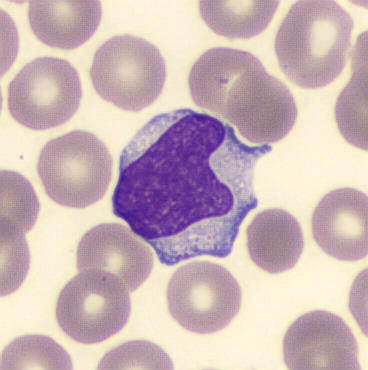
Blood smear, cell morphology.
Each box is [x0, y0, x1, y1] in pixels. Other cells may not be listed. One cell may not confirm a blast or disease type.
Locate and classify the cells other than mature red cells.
Hyperbasophilic/activated lymphocyte: [111, 107, 259, 267]